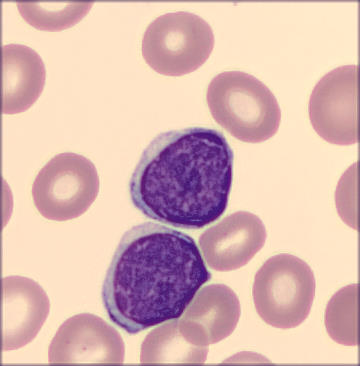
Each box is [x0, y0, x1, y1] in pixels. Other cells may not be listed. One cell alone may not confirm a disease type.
Stained blood film.
Chronic lymphocytic leukemia cell: [102, 223, 207, 334]
Chronic lymphocytic leukemia cell: [128, 125, 236, 229]